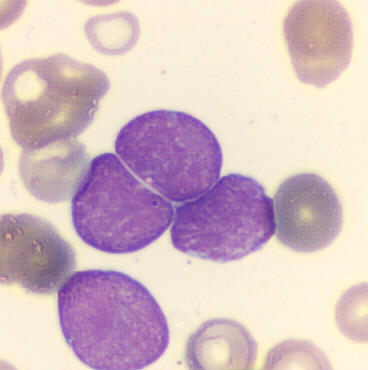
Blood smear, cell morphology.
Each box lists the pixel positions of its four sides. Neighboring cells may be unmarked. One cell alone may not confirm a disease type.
Lymphoblast: left=54, top=267, right=174, bottom=369
Lymphoblast: left=70, top=154, right=170, bottom=256
Lymphoblast: left=114, top=105, right=224, bottom=200
Lymphoblast: left=171, top=170, right=279, bottom=264
4 cells are marked: lymphoblast (4).